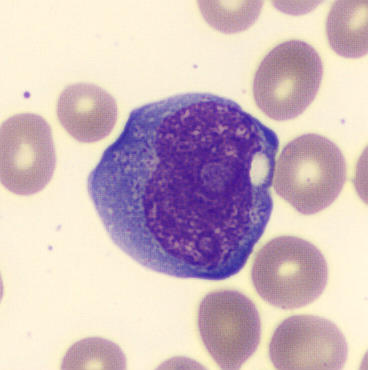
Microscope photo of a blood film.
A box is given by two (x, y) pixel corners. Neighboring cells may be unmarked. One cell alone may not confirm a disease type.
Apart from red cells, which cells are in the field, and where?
Monoblast: (86, 88)-(276, 285)